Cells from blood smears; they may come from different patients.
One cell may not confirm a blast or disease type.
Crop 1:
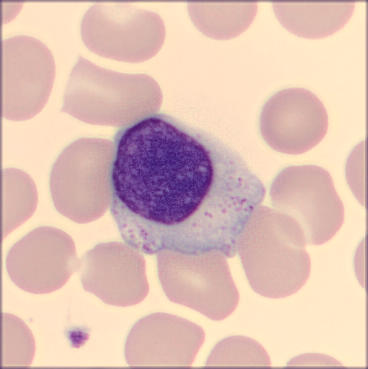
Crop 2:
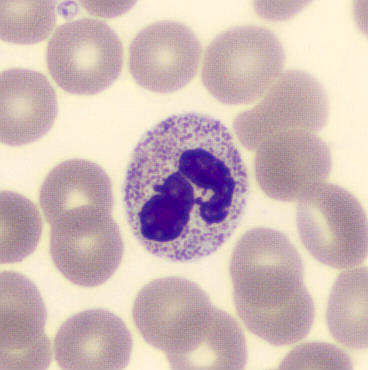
Crop 1: large granular lymphocyte
Crop 2: neutrophil